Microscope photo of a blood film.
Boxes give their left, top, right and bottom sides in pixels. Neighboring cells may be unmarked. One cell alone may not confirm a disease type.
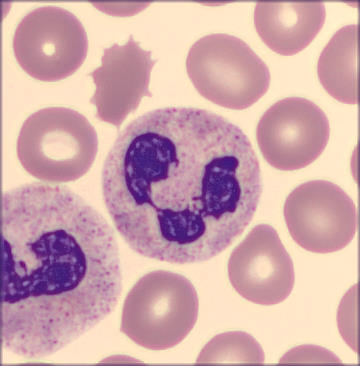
Neutrophil: left=0, top=179, right=121, bottom=360
Neutrophil: left=99, top=105, right=262, bottom=265